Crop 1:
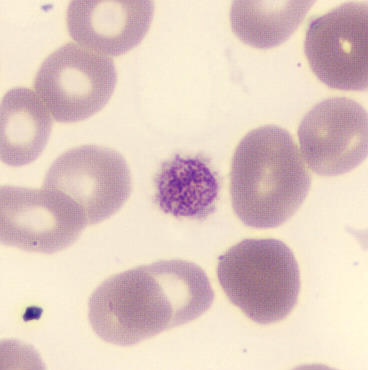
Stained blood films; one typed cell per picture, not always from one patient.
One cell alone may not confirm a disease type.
Giant platelet.
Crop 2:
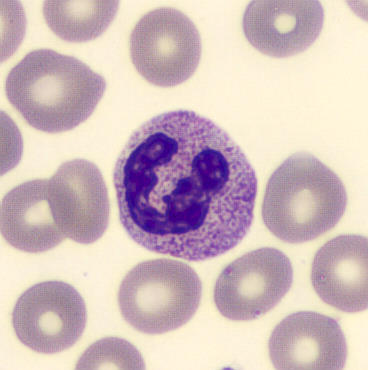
Neutrophil.